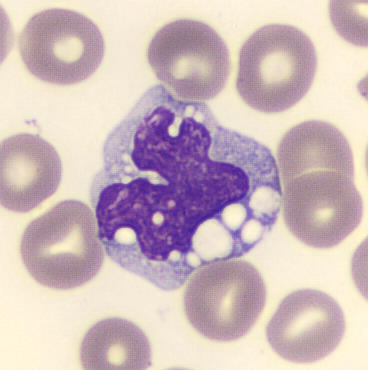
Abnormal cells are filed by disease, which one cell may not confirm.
Blood smear, cell morphology.
Monocyte.